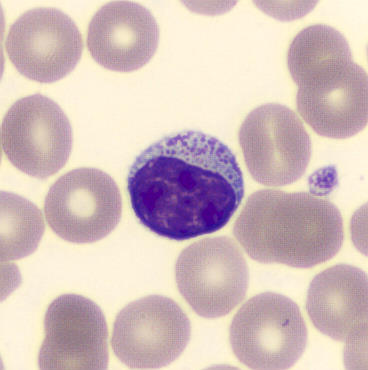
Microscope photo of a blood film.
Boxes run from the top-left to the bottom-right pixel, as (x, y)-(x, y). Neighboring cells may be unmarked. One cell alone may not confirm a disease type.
(125, 127)-(245, 242): large granular lymphocyte